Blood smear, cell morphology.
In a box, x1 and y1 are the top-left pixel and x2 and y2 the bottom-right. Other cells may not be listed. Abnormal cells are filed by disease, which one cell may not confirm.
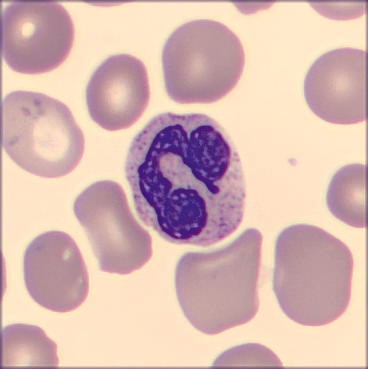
Neutrophil: x1=124 y1=108 x2=246 y2=247